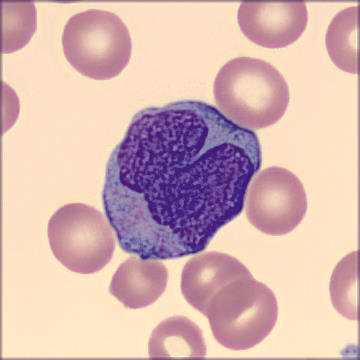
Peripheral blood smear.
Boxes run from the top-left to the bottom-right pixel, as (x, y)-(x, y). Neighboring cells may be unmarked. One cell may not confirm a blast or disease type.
(102, 97)-(263, 259): acute promyelocytic leukemia (AML-M3) cell